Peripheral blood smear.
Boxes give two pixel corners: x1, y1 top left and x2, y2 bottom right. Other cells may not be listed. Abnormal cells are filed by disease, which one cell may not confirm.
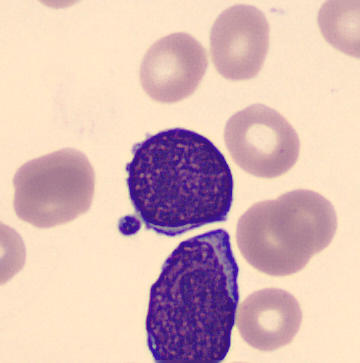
x1=124 y1=125 x2=235 y2=237: lymphoblast
x1=143 y1=226 x2=240 y2=362: lymphoblast